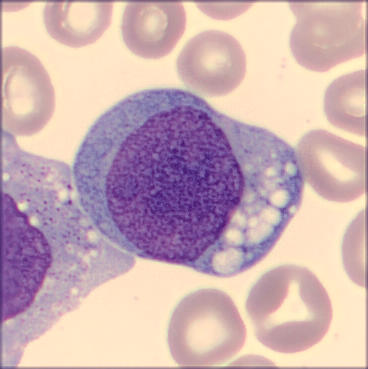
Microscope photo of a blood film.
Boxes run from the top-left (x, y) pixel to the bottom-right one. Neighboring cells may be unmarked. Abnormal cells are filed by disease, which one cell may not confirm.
(74, 84) to (301, 279): monoblast